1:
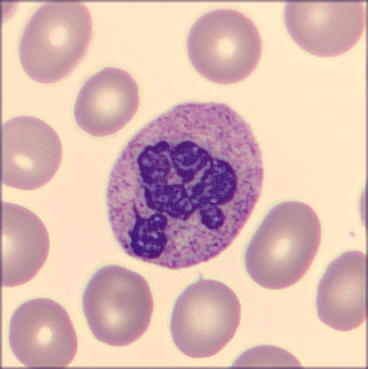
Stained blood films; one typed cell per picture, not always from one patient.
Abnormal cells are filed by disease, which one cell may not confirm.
Neutrophil.
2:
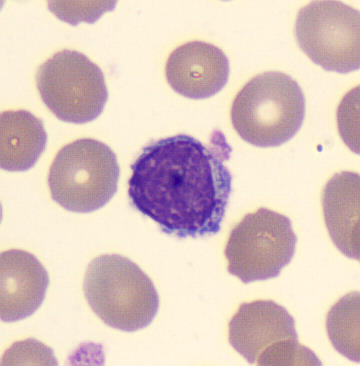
Lymphocyte.
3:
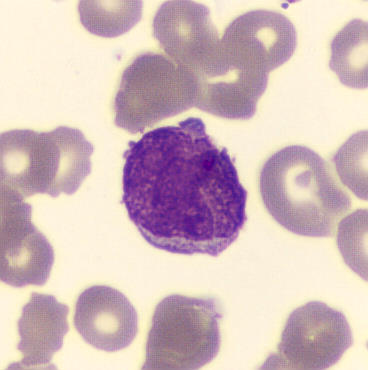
Acute promyelocytic leukemia (AML-M3) cell.
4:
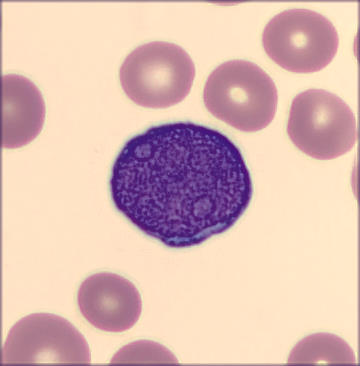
Lymphoblast.